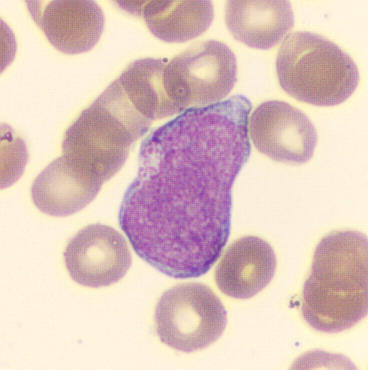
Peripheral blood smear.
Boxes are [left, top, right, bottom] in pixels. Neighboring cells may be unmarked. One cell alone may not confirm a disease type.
Acute promyelocytic leukemia (AML-M3) cell: [115, 100, 255, 280]